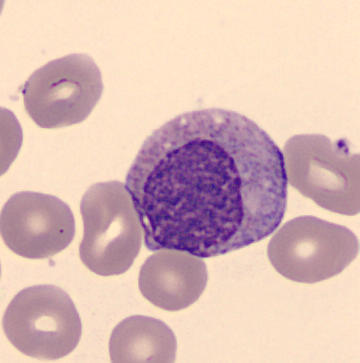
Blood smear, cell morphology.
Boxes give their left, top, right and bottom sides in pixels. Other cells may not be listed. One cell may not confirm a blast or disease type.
Myelocyte: left=123, top=105, right=286, bottom=260